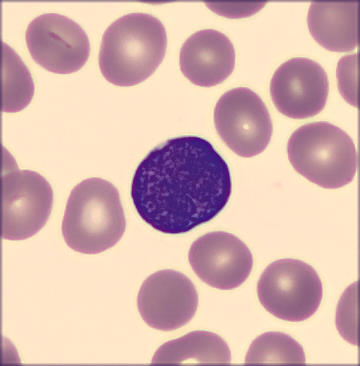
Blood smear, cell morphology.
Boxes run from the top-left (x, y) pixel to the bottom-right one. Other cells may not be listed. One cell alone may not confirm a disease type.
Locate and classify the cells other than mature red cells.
Follicular lymphoma cell: (128, 133) to (232, 235)